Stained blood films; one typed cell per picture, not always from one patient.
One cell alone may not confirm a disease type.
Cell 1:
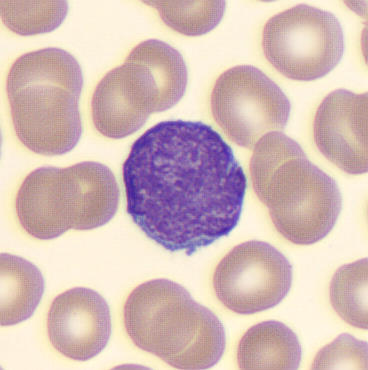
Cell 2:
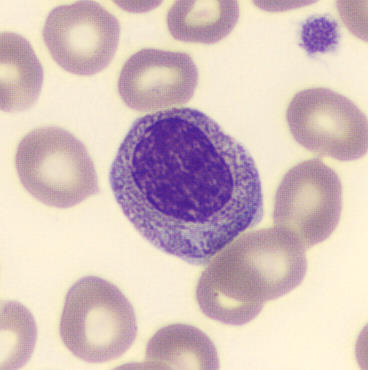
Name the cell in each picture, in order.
Cell 1: mantle cell lymphoma cell
Cell 2: myelocyte